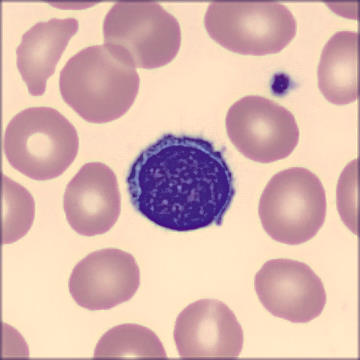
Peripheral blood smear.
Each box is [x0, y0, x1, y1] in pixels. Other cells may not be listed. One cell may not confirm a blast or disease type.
Lymphocyte: [125, 130, 236, 233]